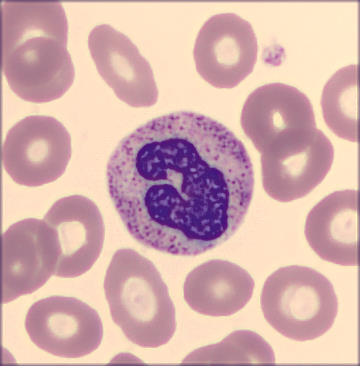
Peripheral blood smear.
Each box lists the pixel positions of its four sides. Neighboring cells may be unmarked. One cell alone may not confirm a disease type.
Neutrophil: left=104, top=108, right=253, bottom=257